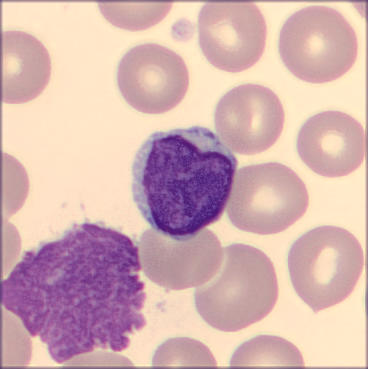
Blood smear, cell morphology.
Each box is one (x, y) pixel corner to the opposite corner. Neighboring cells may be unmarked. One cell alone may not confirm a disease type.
(0, 210) to (144, 369): lysed cell
(131, 123) to (237, 237): chronic lymphocytic leukemia cell